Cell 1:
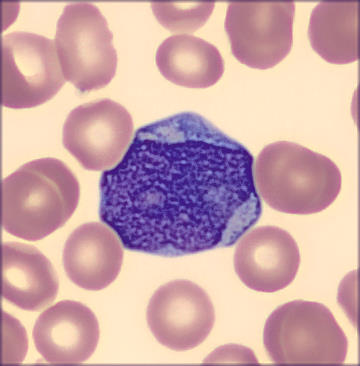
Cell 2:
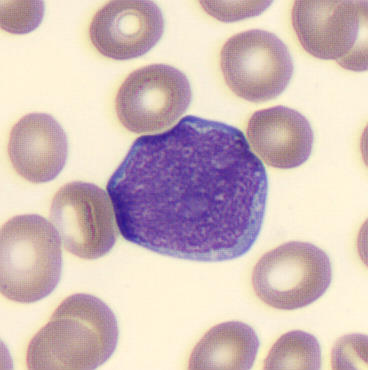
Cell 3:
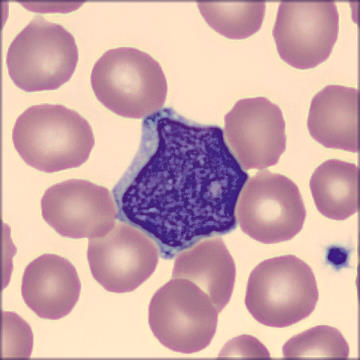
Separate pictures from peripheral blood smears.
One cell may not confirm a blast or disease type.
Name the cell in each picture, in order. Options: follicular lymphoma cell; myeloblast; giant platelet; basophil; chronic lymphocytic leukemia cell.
Cell 1: myeloblast
Cell 2: myeloblast
Cell 3: chronic lymphocytic leukemia cell